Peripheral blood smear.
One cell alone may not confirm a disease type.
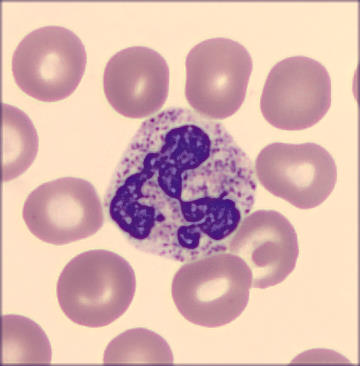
Neutrophil.